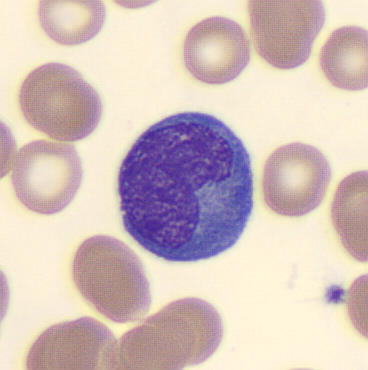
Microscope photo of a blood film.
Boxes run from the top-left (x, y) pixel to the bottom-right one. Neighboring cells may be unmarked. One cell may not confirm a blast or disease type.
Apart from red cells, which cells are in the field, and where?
Hyperbasophilic/activated lymphocyte: (114, 108) to (259, 267)